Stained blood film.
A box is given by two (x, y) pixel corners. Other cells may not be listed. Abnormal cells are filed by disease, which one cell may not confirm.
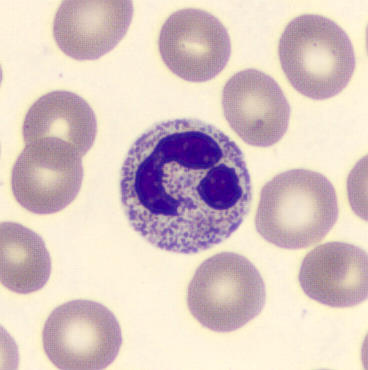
Neutrophil: (117, 115)-(256, 258)